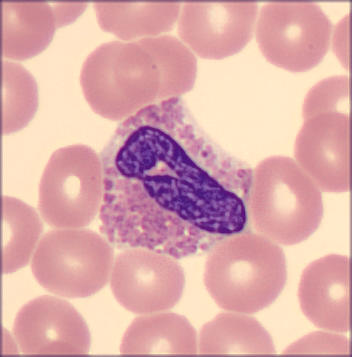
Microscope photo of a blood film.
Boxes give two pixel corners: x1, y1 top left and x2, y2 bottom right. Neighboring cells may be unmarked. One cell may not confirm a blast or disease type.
x1=96 y1=98 x2=251 y2=263: eosinophil